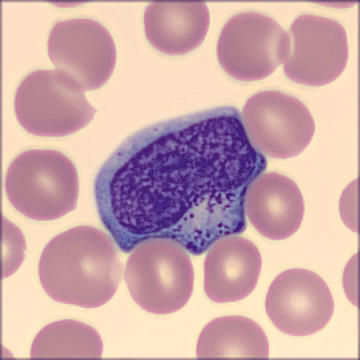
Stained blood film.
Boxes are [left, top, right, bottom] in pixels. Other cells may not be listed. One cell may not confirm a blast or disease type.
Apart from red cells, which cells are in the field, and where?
Hyperbasophilic/activated lymphocyte: [92, 107, 263, 257]